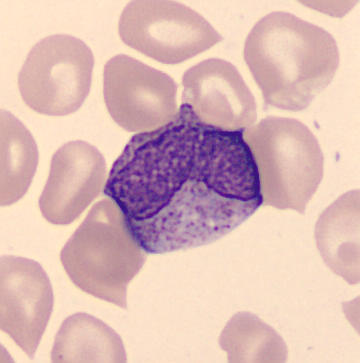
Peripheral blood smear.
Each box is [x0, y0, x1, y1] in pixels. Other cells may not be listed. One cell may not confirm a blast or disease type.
Metamyelocyte: [103, 104, 264, 254]